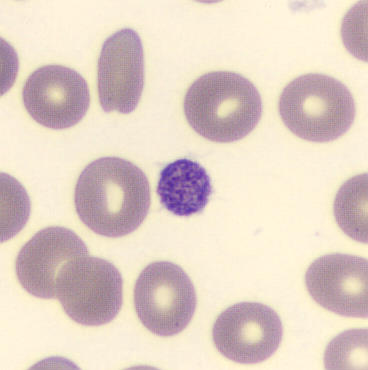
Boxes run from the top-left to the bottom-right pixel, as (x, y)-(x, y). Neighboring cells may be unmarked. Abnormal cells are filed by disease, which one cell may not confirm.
Stained blood film.
Giant platelet: (142, 145)-(217, 215)